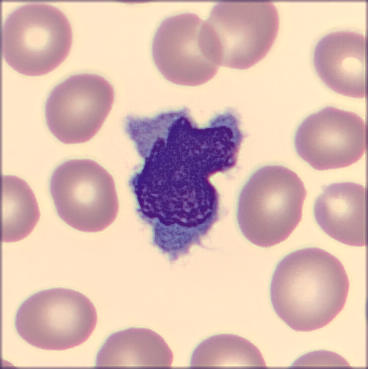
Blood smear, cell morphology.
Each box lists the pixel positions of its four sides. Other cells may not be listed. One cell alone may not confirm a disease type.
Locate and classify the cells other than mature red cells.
Lymphocyte: left=125, top=105, right=244, bottom=261